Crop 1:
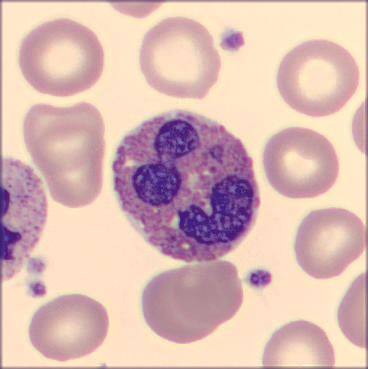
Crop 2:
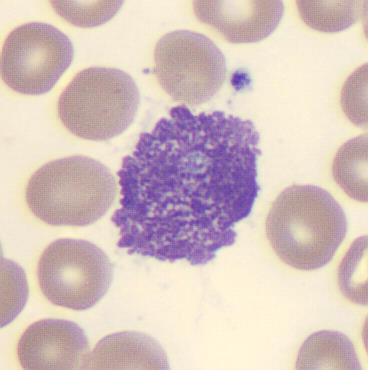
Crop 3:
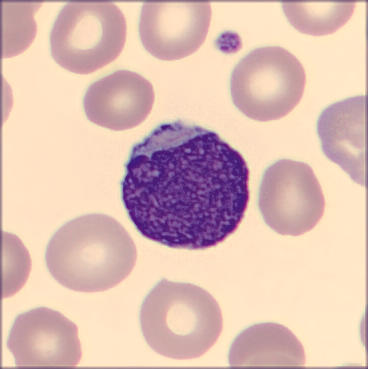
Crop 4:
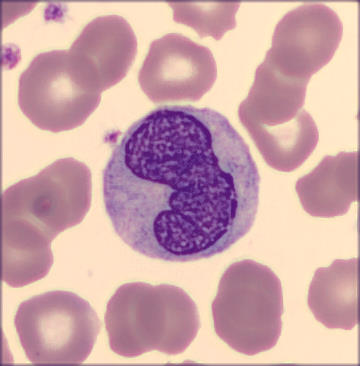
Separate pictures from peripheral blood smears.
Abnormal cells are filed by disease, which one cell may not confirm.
Crop 1: eosinophil
Crop 2: lysed cell
Crop 3: undifferentiated blast
Crop 4: monocyte